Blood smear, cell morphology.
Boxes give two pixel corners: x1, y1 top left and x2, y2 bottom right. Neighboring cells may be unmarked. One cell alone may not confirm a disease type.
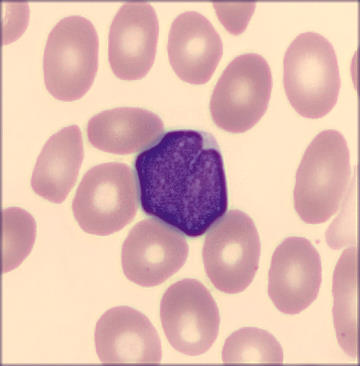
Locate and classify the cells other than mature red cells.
Lymphoblast: x1=133 y1=126 x2=227 y2=237